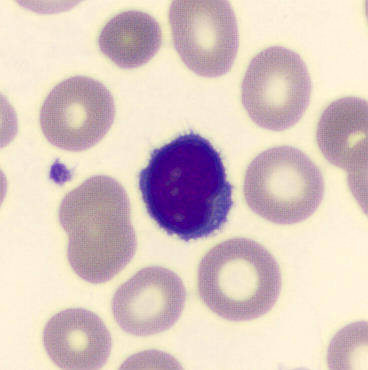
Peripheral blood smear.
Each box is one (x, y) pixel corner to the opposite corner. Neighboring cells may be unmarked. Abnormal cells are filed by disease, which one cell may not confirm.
Lymphocyte: (136, 127) to (235, 241)